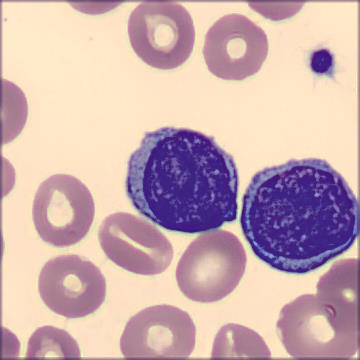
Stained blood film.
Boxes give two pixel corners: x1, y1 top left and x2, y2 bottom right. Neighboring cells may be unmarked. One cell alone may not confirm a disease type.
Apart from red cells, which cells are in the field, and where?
Mantle cell lymphoma cell: x1=125 y1=124 x2=238 y2=234
Mantle cell lymphoma cell: x1=240 y1=155 x2=356 y2=275